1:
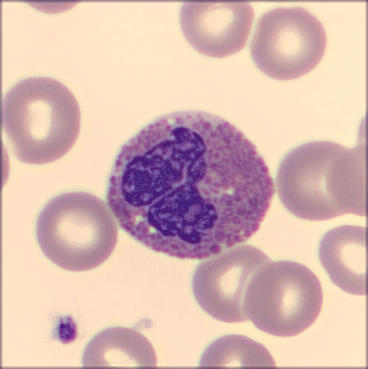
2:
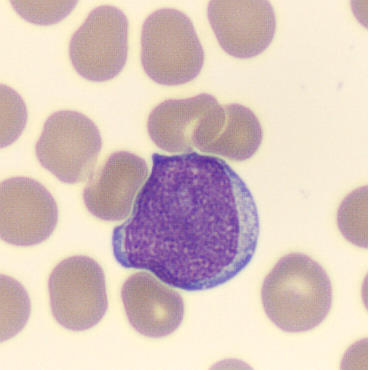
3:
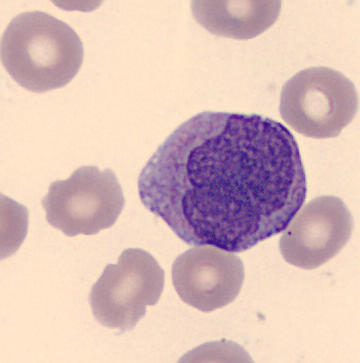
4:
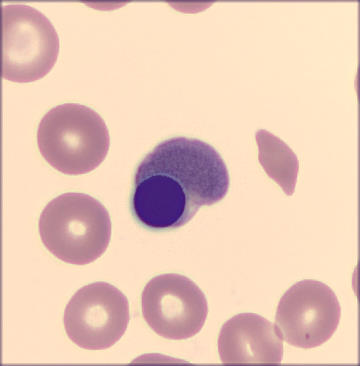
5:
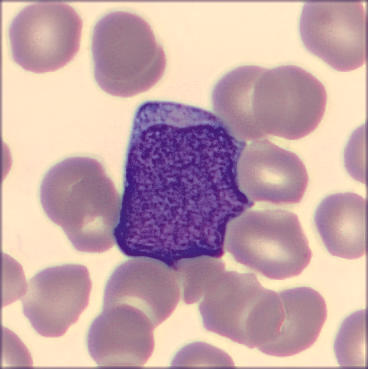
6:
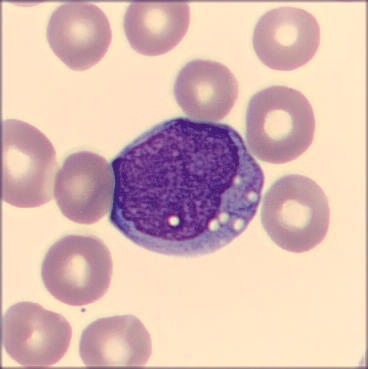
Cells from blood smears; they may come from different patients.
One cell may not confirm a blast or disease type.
1: eosinophil
2: undifferentiated blast
3: acute promyelocytic leukemia (AML-M3) cell
4: erythroblast
5: myeloblast
6: myeloblast